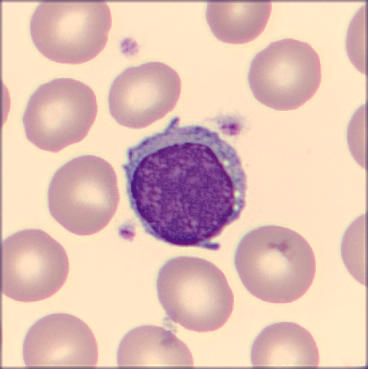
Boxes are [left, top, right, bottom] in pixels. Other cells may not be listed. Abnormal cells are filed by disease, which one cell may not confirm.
Microscope photo of a blood film.
Lymphocyte: [122, 123, 247, 248]